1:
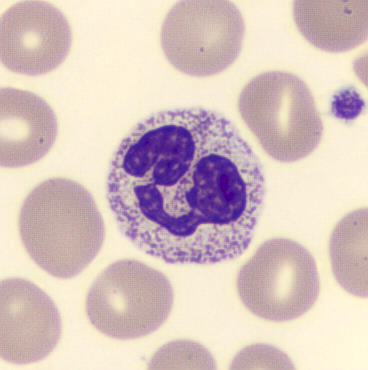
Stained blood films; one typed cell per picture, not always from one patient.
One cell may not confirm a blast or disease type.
Neutrophil.
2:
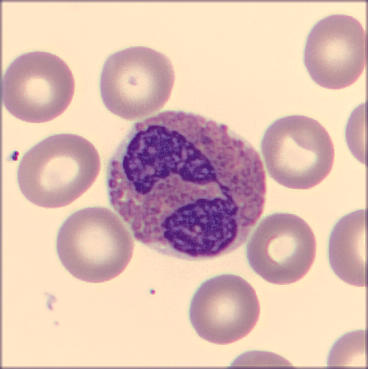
Eosinophil.